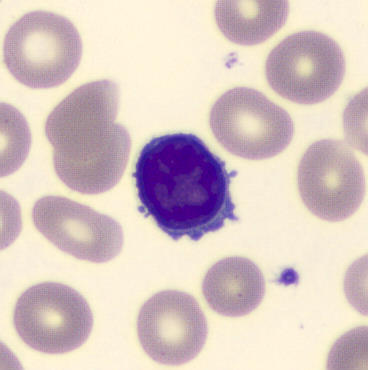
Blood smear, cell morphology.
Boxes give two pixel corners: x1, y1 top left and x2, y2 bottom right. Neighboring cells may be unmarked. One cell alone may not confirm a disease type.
Lymphocyte: x1=132 y1=128 x2=237 y2=242